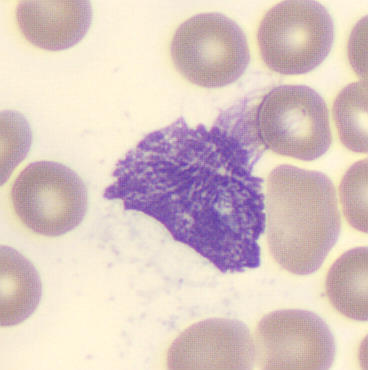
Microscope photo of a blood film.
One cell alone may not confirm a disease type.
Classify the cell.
Lysed cell.